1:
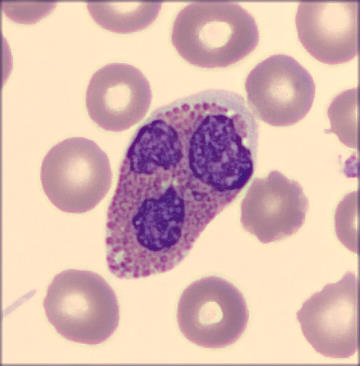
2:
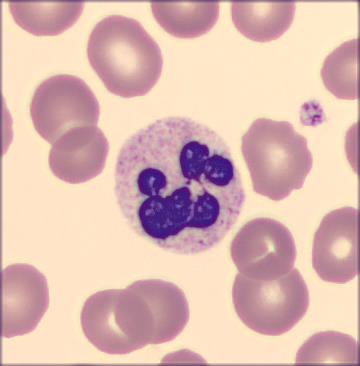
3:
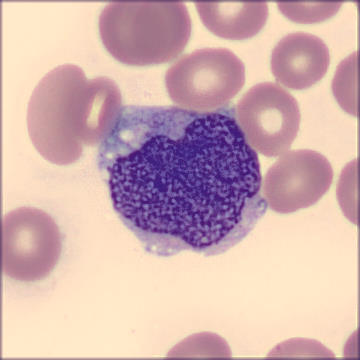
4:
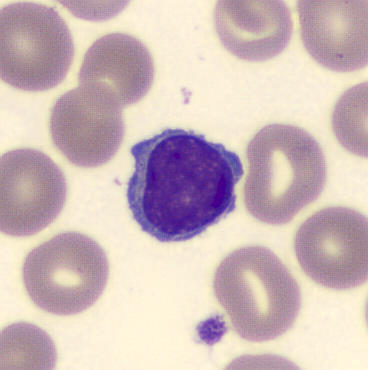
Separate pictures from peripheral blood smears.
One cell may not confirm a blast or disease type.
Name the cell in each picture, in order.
1: eosinophil
2: neutrophil
3: acute promyelocytic leukemia (AML-M3) cell
4: lymphocyte